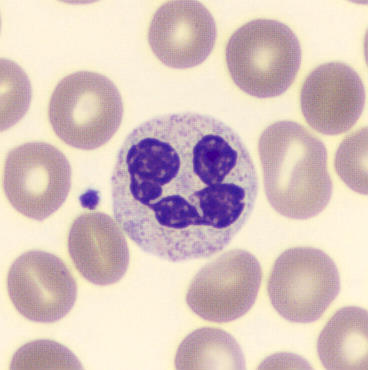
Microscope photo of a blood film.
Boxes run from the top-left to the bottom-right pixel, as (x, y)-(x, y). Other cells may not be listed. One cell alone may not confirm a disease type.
(110, 109)-(260, 264): neutrophil